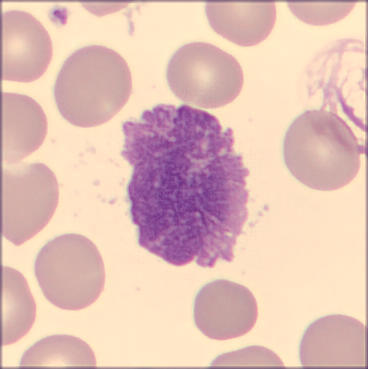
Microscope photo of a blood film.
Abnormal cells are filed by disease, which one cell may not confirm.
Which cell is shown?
This is a lysed cell.